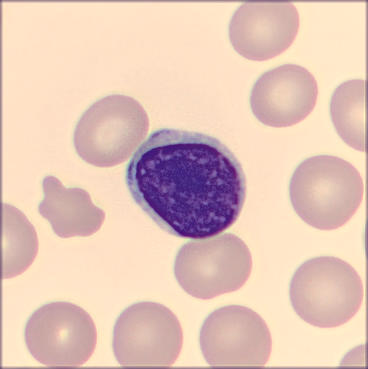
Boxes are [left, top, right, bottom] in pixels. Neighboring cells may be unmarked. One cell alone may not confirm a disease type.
Peripheral blood smear.
[126, 125, 245, 239]: chronic lymphocytic leukemia cell